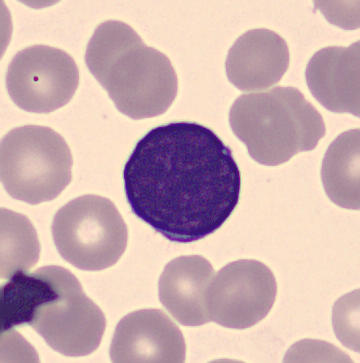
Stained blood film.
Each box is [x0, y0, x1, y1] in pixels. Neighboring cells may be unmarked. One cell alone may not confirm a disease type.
[121, 120, 242, 243]: Sézary cell